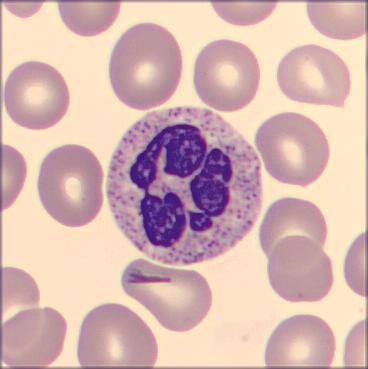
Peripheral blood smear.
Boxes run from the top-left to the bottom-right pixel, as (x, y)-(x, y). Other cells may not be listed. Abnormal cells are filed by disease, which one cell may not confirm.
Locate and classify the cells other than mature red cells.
Neutrophil: (104, 105)-(263, 267)